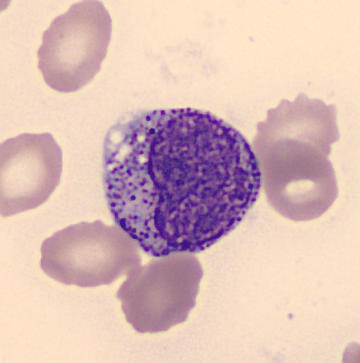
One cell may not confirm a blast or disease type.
Blood smear, cell morphology.
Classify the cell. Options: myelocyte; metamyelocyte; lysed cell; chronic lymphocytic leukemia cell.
The cell is a myelocyte.